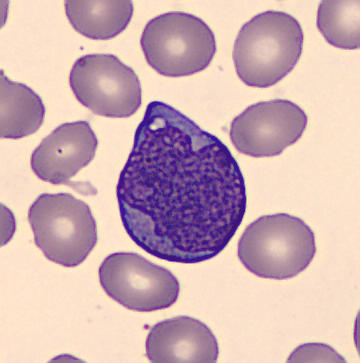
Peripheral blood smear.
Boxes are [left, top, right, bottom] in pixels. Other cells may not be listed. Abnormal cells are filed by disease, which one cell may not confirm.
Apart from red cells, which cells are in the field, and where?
Myeloblast: [32, 352, 108, 362]
Myeloblast: [112, 101, 249, 264]